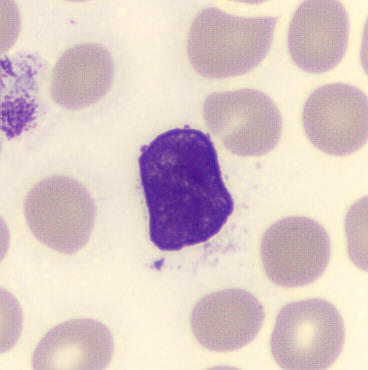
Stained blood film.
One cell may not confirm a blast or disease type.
Cell type: chronic lymphocytic leukemia cell.